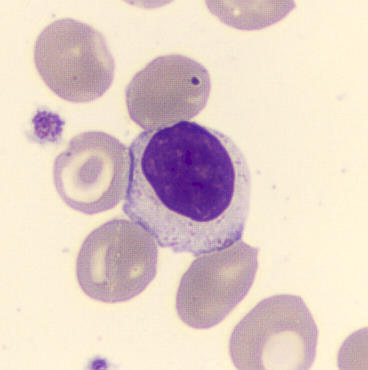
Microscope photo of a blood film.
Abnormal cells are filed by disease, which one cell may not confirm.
The cell is a lymphocyte.